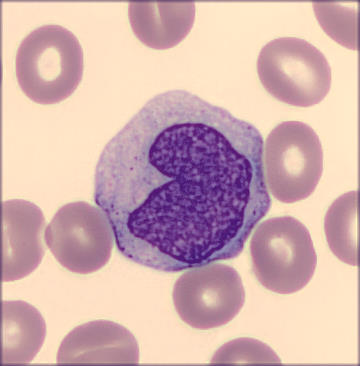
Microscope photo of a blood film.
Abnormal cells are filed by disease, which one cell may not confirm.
Monocyte.